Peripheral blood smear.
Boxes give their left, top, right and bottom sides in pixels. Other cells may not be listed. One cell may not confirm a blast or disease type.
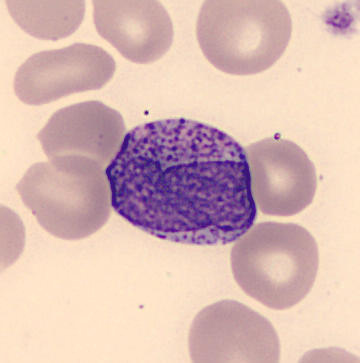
Myelocyte: left=102, top=115, right=255, bottom=249